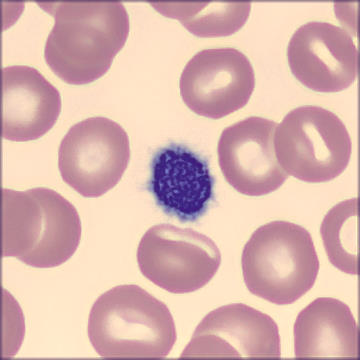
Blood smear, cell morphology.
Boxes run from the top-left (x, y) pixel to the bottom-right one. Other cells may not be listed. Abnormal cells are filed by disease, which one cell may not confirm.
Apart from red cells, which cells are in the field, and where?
Giant platelet: (146, 142) to (218, 224)